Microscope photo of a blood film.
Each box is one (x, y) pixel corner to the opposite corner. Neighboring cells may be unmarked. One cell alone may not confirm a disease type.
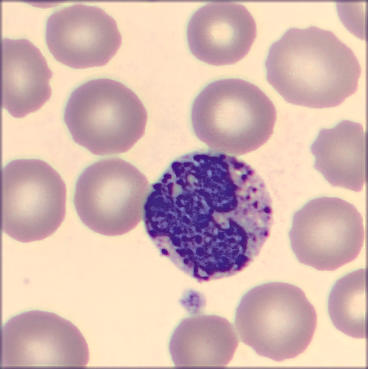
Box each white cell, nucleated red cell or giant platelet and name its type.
Basophil: (142, 147) to (273, 283)